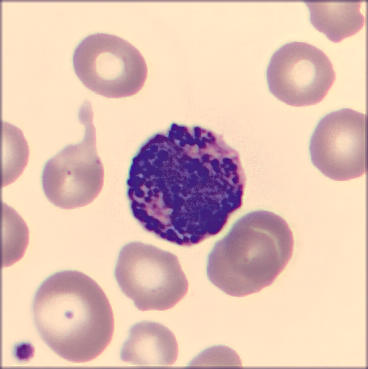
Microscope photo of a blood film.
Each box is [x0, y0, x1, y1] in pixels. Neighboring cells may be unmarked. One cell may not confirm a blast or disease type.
[124, 121, 246, 248]: basophil